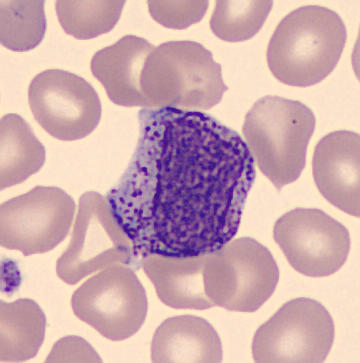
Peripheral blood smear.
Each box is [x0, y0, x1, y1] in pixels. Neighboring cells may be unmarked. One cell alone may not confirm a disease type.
Myelocyte: [107, 105, 256, 259]